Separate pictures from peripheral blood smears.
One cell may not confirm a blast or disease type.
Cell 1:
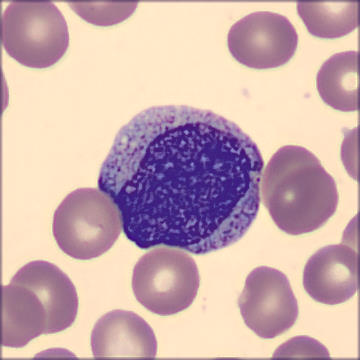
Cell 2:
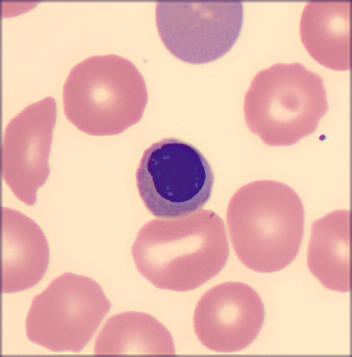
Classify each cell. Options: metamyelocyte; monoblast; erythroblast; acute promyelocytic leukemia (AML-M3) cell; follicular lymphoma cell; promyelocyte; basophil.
Cell 1: acute promyelocytic leukemia (AML-M3) cell
Cell 2: erythroblast